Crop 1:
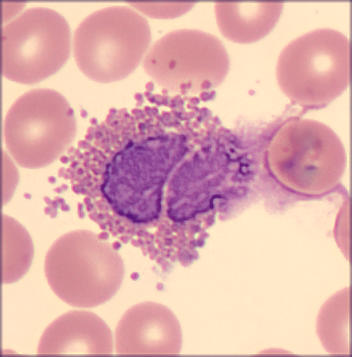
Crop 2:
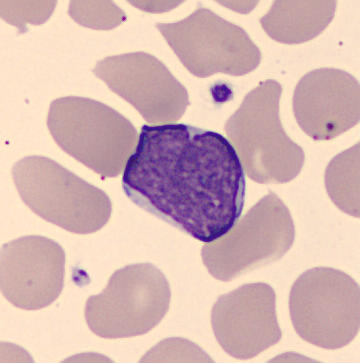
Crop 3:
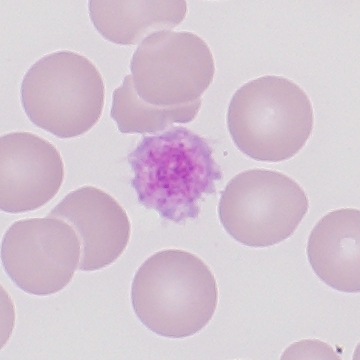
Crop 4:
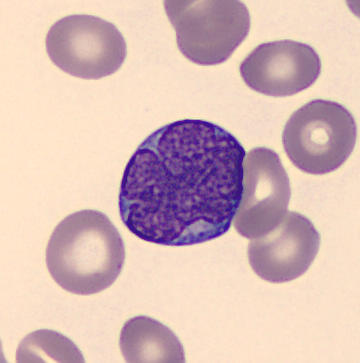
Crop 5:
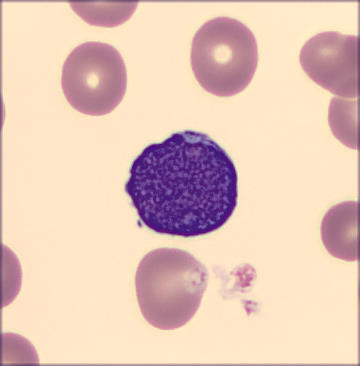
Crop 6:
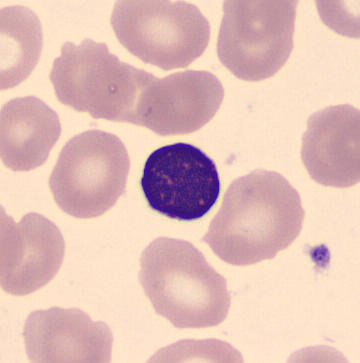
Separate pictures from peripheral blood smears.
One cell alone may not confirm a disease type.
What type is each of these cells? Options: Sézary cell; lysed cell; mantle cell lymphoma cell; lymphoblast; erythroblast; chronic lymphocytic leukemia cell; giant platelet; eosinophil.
Crop 1: eosinophil
Crop 2: mantle cell lymphoma cell
Crop 3: giant platelet
Crop 4: lymphoblast
Crop 5: lymphoblast
Crop 6: chronic lymphocytic leukemia cell